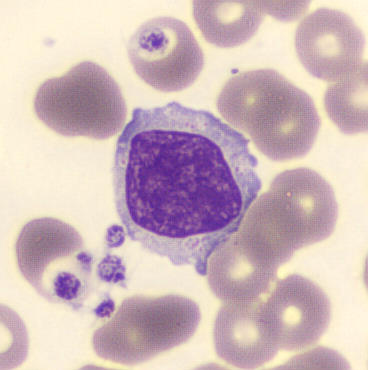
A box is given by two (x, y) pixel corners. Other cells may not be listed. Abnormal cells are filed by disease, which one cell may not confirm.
Blood smear, cell morphology.
(111, 101)-(260, 270): hyperbasophilic/activated lymphocyte